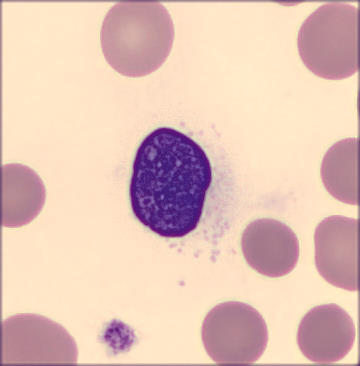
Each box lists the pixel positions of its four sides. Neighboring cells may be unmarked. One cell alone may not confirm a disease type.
Peripheral blood smear.
left=127, top=124, right=213, bottom=238: lysed cell